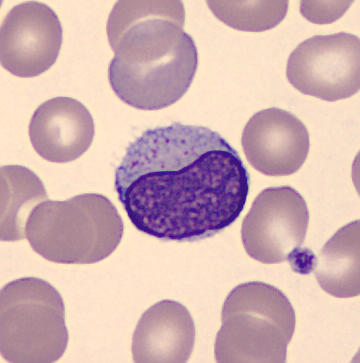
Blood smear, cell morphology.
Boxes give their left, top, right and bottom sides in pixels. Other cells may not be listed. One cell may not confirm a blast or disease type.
left=114, top=120, right=251, bottom=245: large granular lymphocyte